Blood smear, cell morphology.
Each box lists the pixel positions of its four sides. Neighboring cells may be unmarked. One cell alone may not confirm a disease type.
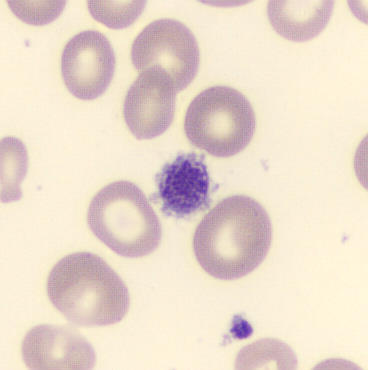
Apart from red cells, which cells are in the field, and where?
Giant platelet: left=152, top=154, right=213, bottom=218